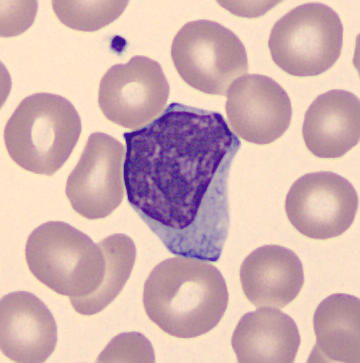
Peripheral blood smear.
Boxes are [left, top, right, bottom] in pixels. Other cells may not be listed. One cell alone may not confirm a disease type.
[120, 103, 241, 261]: chronic lymphocytic leukemia cell